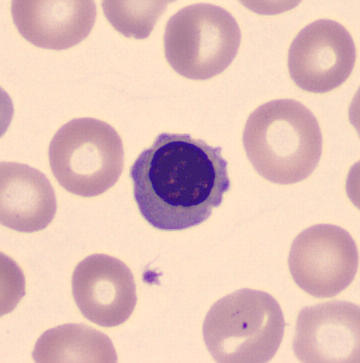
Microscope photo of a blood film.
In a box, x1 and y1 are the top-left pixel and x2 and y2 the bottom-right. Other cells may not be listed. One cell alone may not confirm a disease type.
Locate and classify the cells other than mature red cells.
Erythroblast: x1=129 y1=130 x2=228 y2=232